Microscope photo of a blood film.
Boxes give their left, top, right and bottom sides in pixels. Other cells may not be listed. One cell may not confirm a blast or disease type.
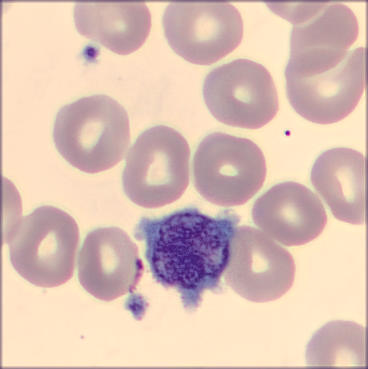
Giant platelet: left=136, top=205, right=239, bottom=304